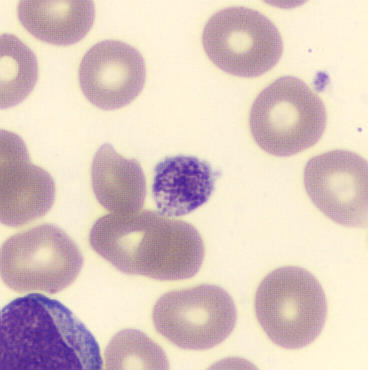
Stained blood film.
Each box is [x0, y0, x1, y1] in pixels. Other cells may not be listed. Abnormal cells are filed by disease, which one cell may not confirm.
Giant platelet: [129, 131, 229, 210]